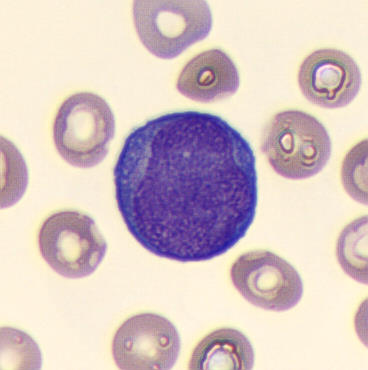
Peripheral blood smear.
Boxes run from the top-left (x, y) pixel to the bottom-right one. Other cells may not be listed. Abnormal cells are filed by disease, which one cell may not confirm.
Acute promyelocytic leukemia (AML-M3) cell: (110, 108) to (263, 266)